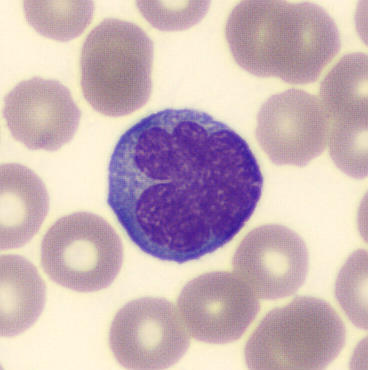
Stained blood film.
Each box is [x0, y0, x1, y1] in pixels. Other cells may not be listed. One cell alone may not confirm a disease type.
[105, 103, 265, 264]: hyperbasophilic/activated lymphocyte